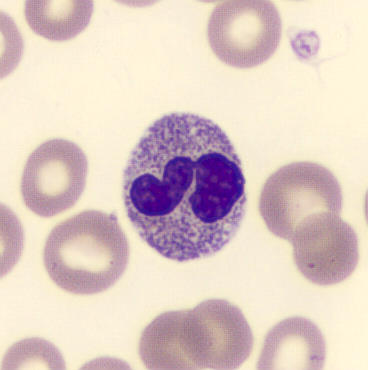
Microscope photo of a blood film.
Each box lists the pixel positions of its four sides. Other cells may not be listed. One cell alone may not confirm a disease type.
Neutrophil: left=121, top=110, right=251, bottom=265